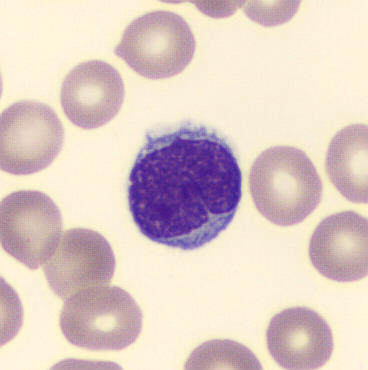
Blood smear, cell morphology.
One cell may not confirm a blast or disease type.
Marginal zone lymphoma cell.